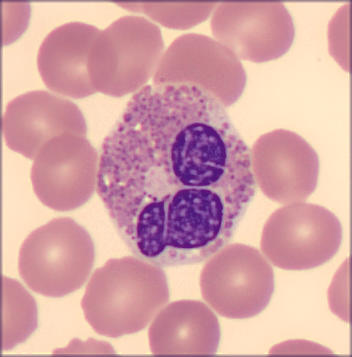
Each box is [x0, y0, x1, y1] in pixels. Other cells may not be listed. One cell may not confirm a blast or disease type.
Microscope photo of a blood film.
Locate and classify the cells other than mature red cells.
Eosinophil: [97, 82, 255, 268]